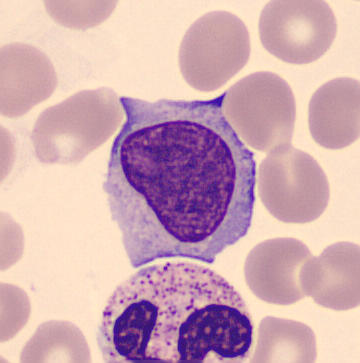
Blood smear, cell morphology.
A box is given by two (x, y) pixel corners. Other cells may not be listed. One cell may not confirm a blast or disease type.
(74, 263)-(268, 363): neutrophil
(101, 96)-(256, 272): marginal zone lymphoma cell